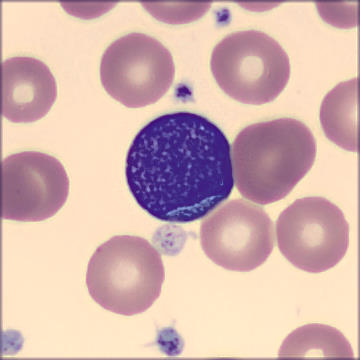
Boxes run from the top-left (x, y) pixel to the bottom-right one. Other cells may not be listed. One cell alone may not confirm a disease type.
Blood smear, cell morphology.
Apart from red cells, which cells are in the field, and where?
Undifferentiated blast: (124, 110) to (234, 224)